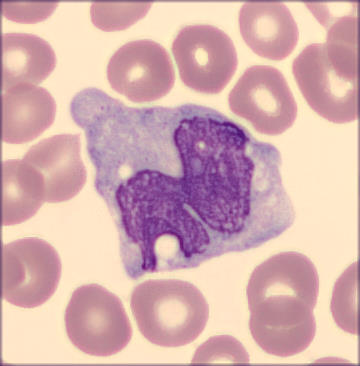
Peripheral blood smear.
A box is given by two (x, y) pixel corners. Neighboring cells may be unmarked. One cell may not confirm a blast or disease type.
(85, 99)-(297, 278): monocyte